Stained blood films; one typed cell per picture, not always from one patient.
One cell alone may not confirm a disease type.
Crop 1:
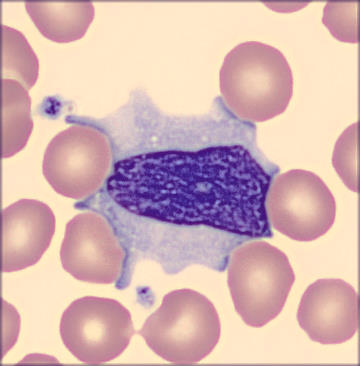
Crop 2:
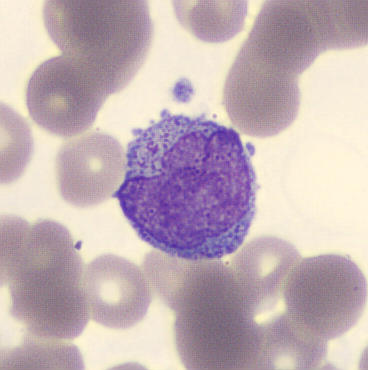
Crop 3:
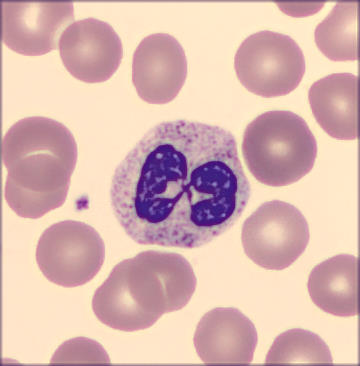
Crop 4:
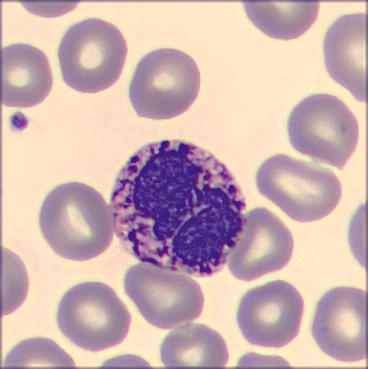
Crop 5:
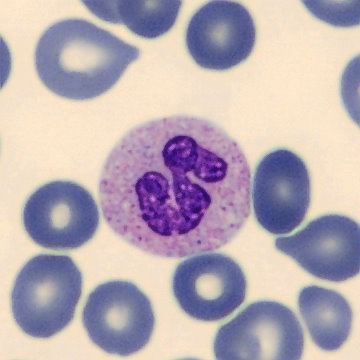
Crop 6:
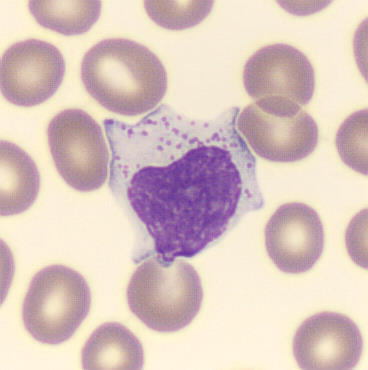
Crop 1: marginal zone lymphoma cell
Crop 2: monoblast
Crop 3: neutrophil
Crop 4: basophil
Crop 5: neutrophil
Crop 6: large granular lymphocyte